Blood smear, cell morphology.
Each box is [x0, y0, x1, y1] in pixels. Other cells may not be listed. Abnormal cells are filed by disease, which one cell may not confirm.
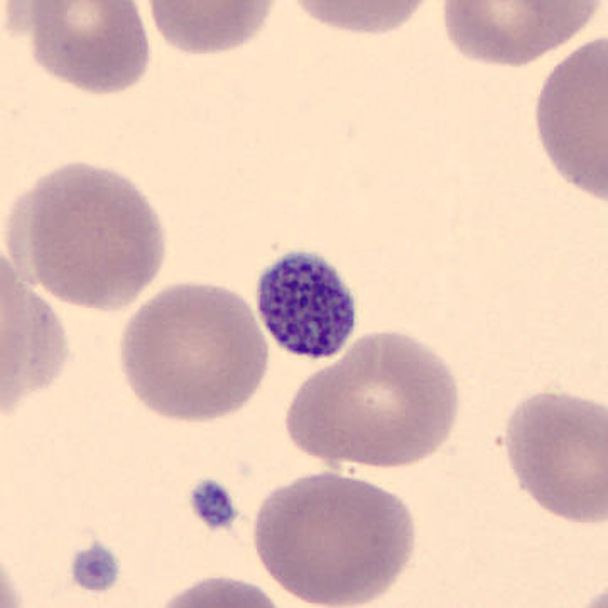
Giant platelet: [219, 233, 359, 353]